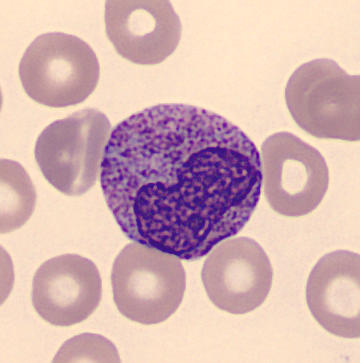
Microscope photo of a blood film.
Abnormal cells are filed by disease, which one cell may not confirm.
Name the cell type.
The cell is a metamyelocyte.